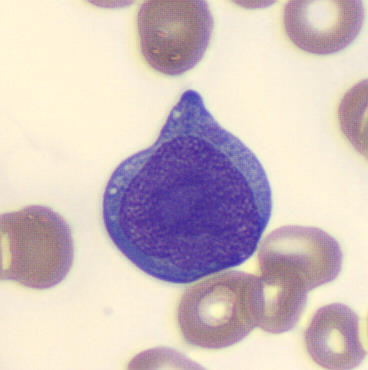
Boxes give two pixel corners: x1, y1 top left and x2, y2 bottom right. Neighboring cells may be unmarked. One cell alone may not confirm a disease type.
Microscope photo of a blood film.
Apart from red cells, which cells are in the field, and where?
Myeloblast: x1=99 y1=86 x2=274 y2=290